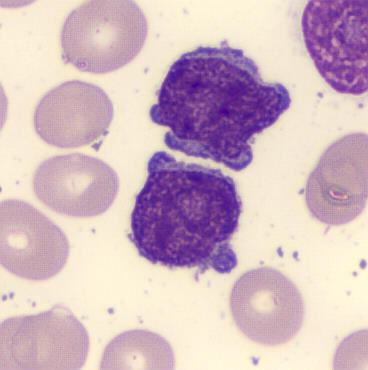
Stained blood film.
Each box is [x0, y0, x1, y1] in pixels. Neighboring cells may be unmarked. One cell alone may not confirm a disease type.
Lymphoblast: [127, 151, 245, 273]
Lymphoblast: [147, 42, 289, 171]